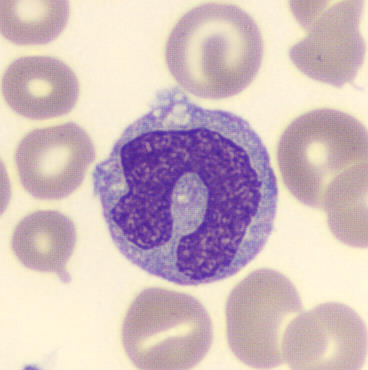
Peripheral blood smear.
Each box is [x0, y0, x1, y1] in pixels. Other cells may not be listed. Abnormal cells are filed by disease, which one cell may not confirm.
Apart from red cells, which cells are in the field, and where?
Monocyte: [91, 85, 277, 291]